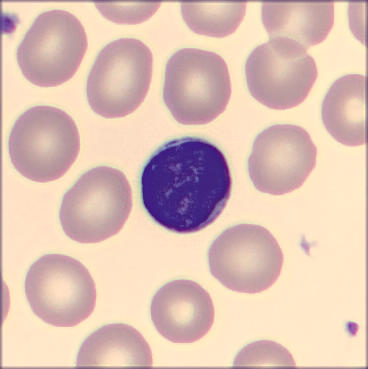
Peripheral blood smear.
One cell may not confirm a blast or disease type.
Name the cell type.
Chronic lymphocytic leukemia cell.